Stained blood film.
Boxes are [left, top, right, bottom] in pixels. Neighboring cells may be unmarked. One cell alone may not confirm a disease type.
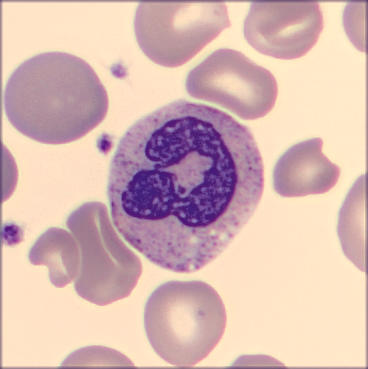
Neutrophil: [105, 99, 264, 274]